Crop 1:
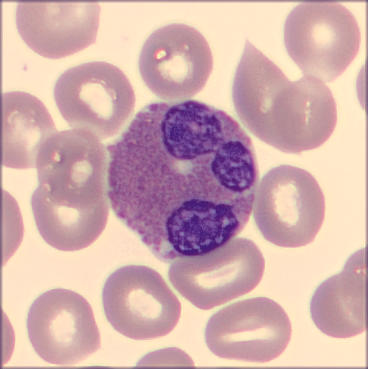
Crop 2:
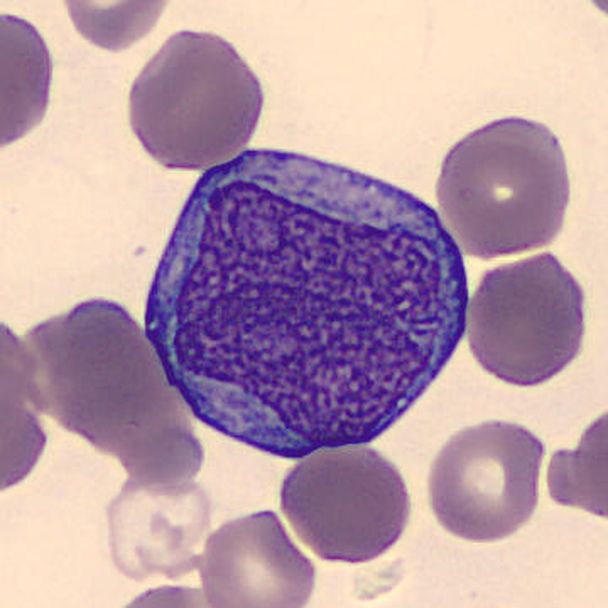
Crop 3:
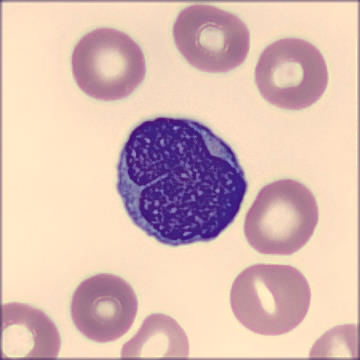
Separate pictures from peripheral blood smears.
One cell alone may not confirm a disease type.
Crop 1: eosinophil
Crop 2: myeloblast
Crop 3: undifferentiated blast